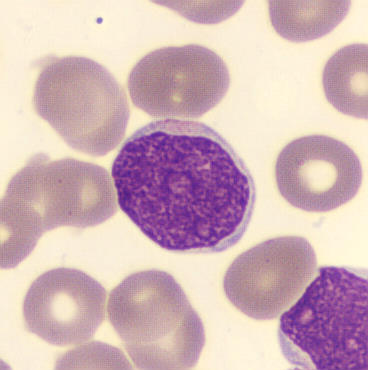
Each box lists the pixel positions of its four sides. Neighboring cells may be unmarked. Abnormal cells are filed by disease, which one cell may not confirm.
Stained blood film.
left=110, top=117, right=257, bottom=257: myeloblast